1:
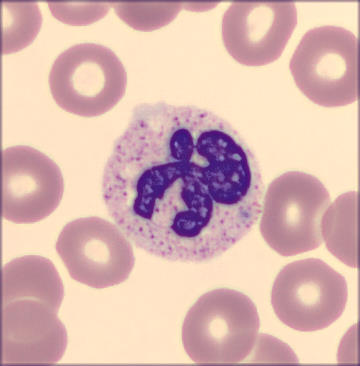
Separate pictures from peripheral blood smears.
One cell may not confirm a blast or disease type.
Neutrophil.
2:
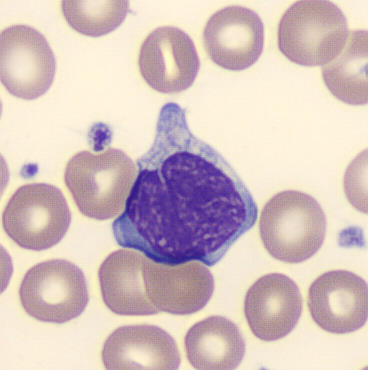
Hyperbasophilic/activated lymphocyte.
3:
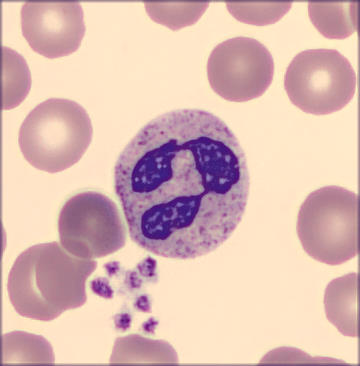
Neutrophil.